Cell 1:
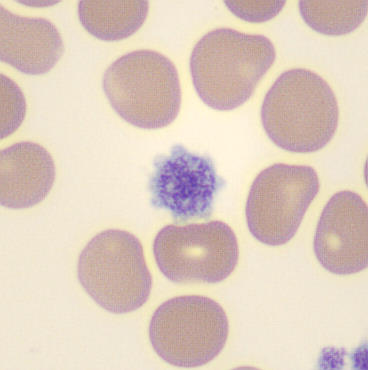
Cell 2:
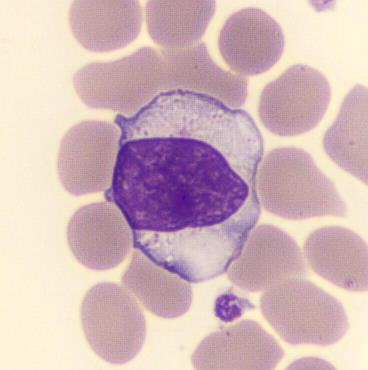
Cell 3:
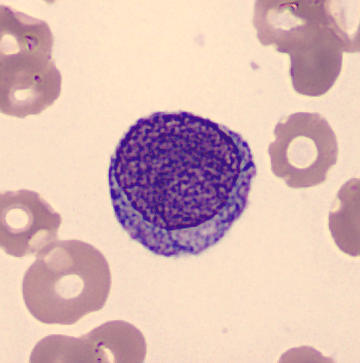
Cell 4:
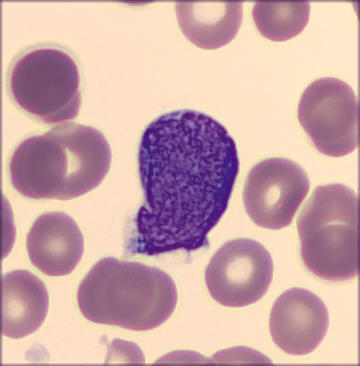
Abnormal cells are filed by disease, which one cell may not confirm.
Cells from blood smears; they may come from different patients.
Cell 1: giant platelet
Cell 2: hyperbasophilic/activated lymphocyte
Cell 3: monoblast
Cell 4: acute promyelocytic leukemia (AML-M3) cell